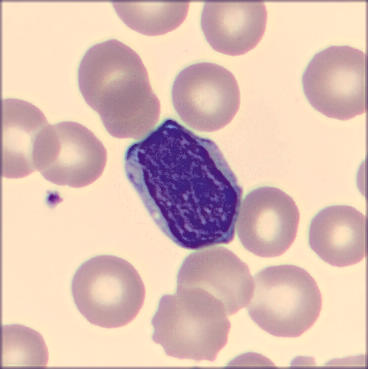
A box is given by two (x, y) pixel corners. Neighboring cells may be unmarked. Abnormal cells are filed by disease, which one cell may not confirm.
Blood smear, cell morphology.
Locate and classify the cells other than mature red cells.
Chronic lymphocytic leukemia cell: (123, 118)-(243, 250)